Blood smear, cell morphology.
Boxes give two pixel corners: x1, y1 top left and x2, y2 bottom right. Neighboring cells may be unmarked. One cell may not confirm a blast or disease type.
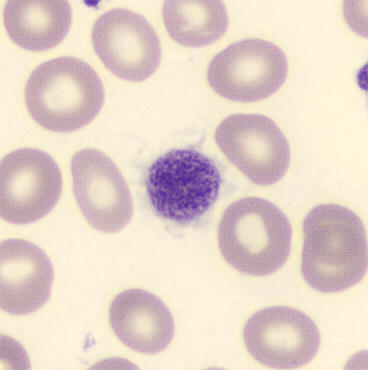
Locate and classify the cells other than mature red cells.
Giant platelet: x1=142 y1=147 x2=225 y2=229